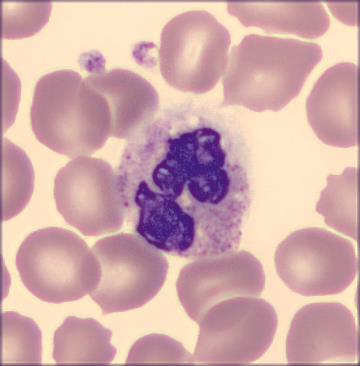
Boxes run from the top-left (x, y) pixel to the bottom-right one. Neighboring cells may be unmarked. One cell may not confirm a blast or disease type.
Peripheral blood smear.
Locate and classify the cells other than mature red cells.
Neutrophil: (118, 102) to (255, 260)